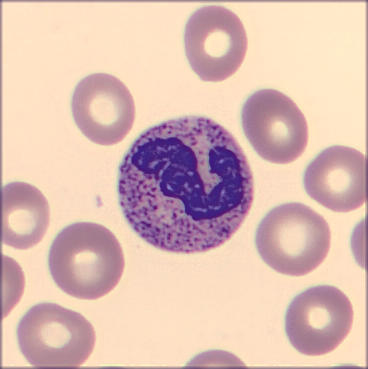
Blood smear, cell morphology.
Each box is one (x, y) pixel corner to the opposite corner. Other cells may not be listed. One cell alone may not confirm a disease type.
Neutrophil: (114, 114) to (256, 258)